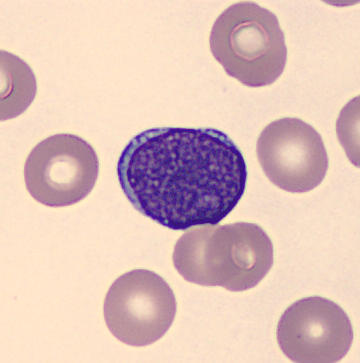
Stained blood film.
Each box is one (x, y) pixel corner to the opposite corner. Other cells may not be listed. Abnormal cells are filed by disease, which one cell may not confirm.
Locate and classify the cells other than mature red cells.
Lymphoblast: (116, 122) to (248, 231)